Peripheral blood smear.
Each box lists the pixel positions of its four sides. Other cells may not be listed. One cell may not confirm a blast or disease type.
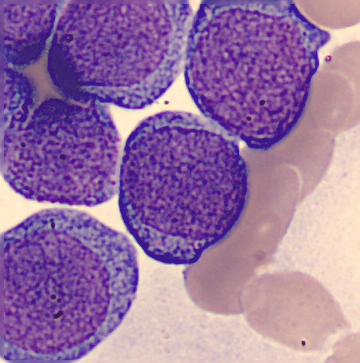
4 cells are marked: monoblast (4).
left=0, top=193, right=136, bottom=363: monoblast
left=6, top=92, right=117, bottom=194: monoblast
left=116, top=108, right=251, bottom=265: monoblast
left=189, top=0, right=309, bottom=135: monoblast